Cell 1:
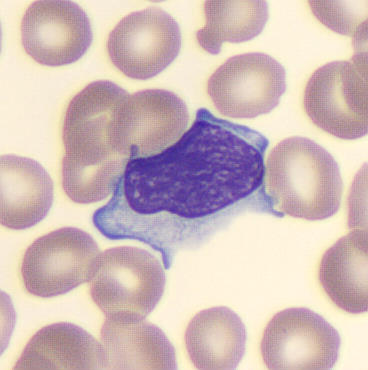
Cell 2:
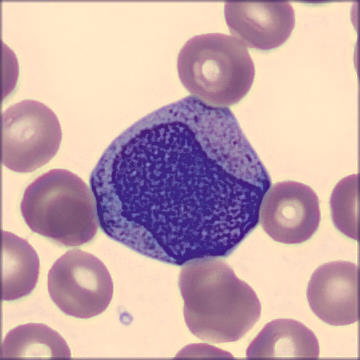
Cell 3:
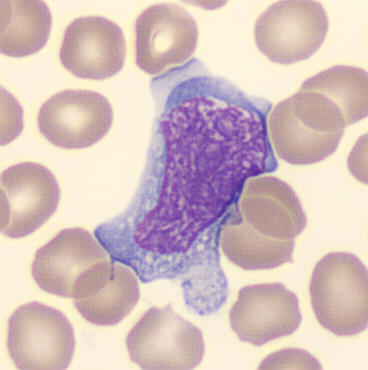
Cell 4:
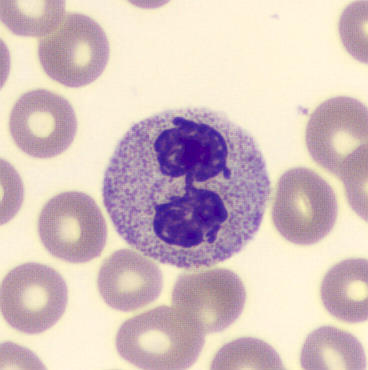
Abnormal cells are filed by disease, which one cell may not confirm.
Cells from blood smears; they may come from different patients.
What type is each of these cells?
Cell 1: hyperbasophilic/activated lymphocyte
Cell 2: acute promyelocytic leukemia (AML-M3) cell
Cell 3: hyperbasophilic/activated lymphocyte
Cell 4: neutrophil